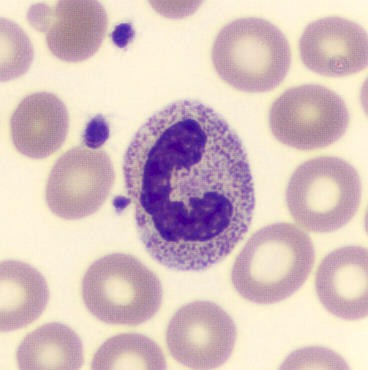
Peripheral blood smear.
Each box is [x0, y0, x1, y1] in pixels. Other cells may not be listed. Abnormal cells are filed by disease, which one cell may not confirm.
Neutrophil: [122, 98, 260, 273]